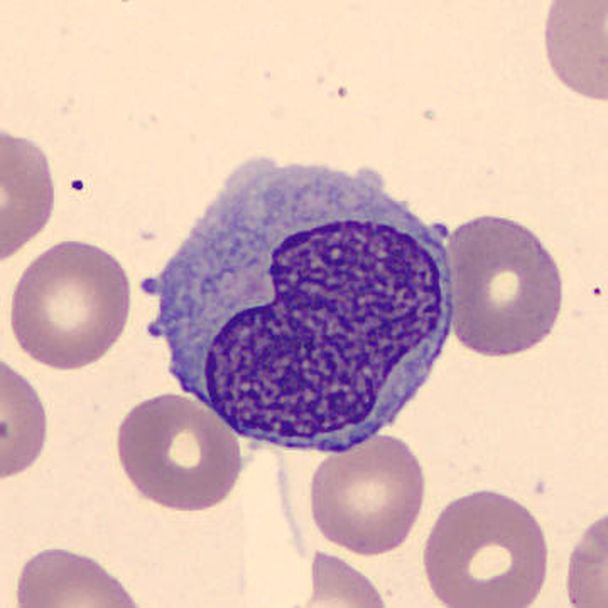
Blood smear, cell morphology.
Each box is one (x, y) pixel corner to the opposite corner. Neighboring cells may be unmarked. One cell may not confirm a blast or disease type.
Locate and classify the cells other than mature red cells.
Monoblast: (148, 157) to (456, 456)